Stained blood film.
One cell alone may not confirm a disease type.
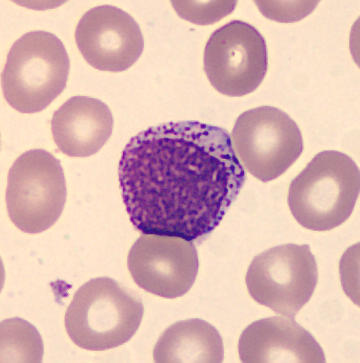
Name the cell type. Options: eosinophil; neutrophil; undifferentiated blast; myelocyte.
This is a myelocyte.